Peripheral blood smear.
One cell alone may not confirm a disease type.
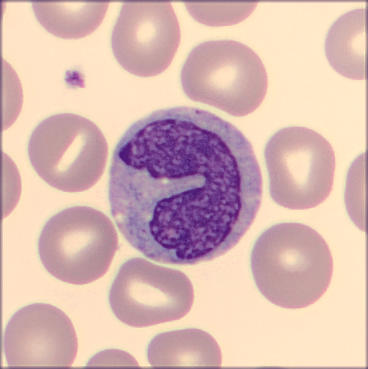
Classified as a monocyte.